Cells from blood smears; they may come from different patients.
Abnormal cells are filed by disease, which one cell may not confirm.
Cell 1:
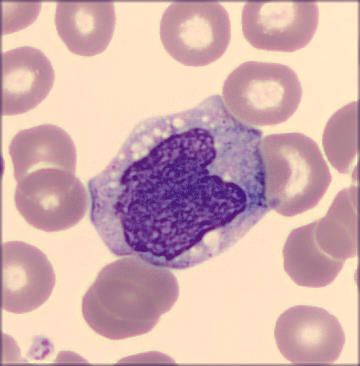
Monocyte.
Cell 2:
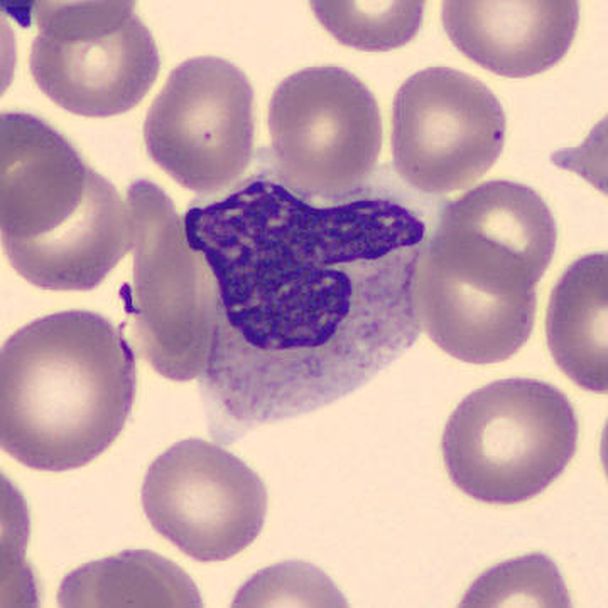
Metamyelocyte.
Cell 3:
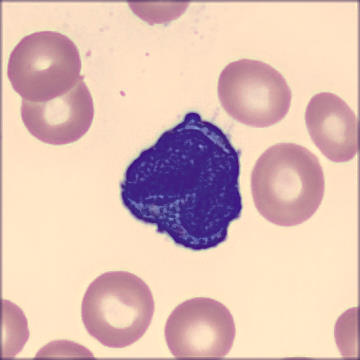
Acute promyelocytic leukemia (AML-M3) cell.
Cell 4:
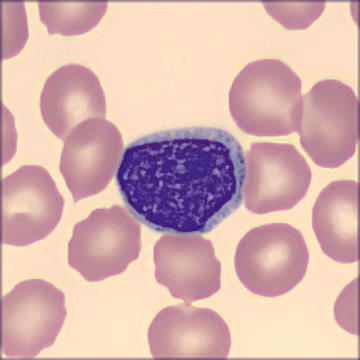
Chronic lymphocytic leukemia cell.